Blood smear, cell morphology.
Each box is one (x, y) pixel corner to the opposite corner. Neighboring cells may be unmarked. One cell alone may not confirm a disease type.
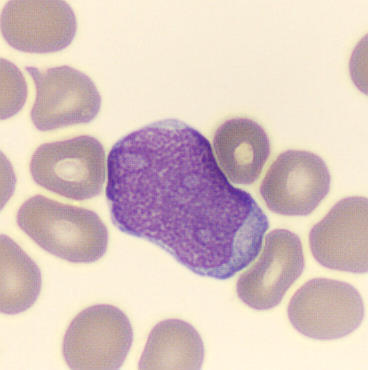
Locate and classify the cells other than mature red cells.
Undifferentiated blast: (101, 115) to (267, 286)